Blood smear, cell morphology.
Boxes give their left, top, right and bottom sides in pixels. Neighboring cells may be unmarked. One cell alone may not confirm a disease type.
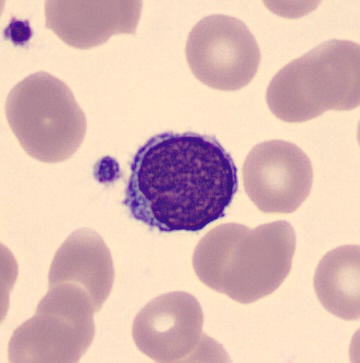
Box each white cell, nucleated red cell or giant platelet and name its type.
Marginal zone lymphoma cell: left=123, top=129, right=238, bottom=234